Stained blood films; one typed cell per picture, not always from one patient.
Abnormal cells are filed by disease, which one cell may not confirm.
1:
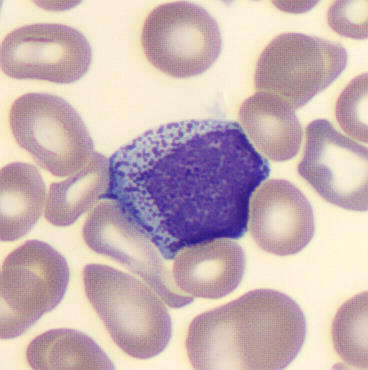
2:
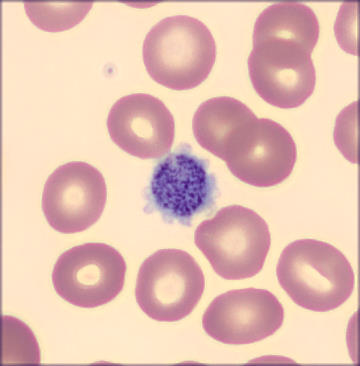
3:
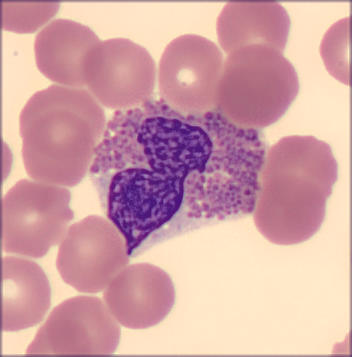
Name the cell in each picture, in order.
1: promyelocyte
2: giant platelet
3: eosinophil